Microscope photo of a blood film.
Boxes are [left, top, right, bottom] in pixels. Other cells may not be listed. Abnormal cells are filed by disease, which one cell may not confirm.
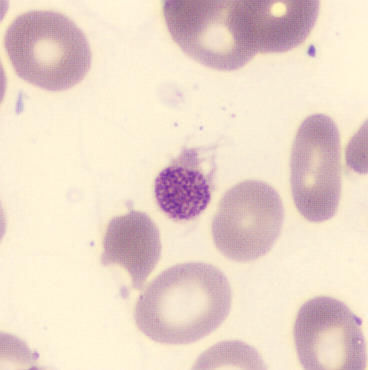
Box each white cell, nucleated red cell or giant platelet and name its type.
Giant platelet: [153, 143, 217, 222]